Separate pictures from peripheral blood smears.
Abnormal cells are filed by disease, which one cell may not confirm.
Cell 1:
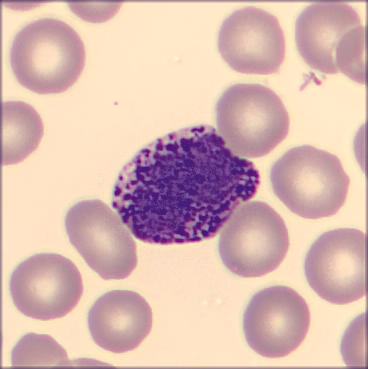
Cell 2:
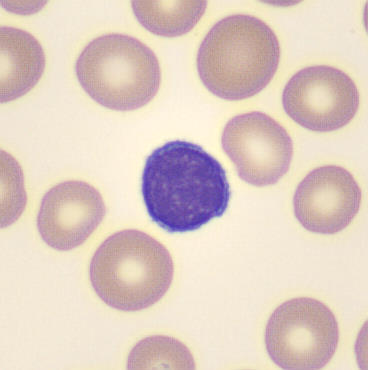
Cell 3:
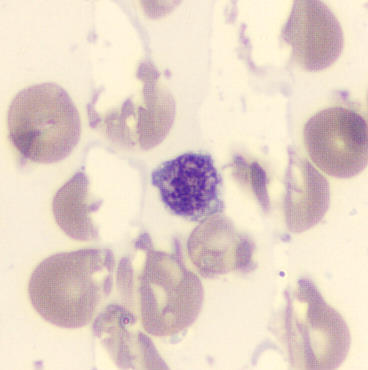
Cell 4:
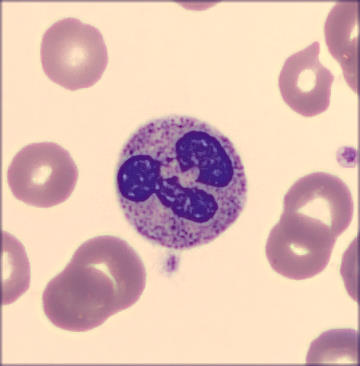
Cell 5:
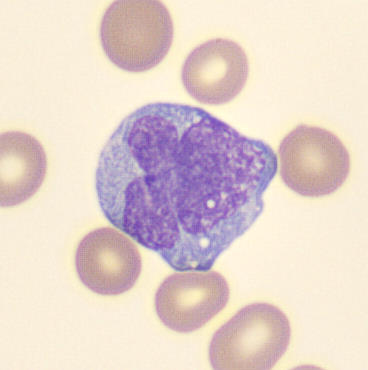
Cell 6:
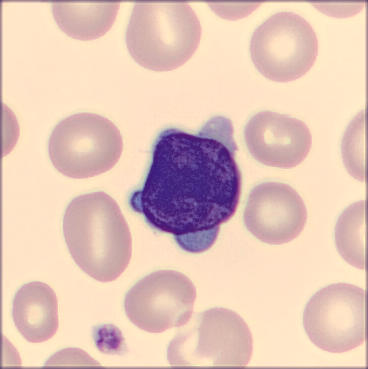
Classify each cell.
Cell 1: basophil
Cell 2: lymphocyte
Cell 3: giant platelet
Cell 4: neutrophil
Cell 5: monocyte
Cell 6: Sézary cell